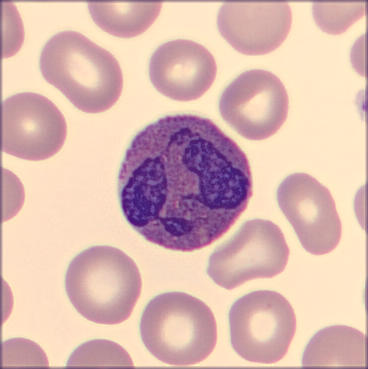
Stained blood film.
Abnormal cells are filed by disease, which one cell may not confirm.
Cell type: eosinophil.